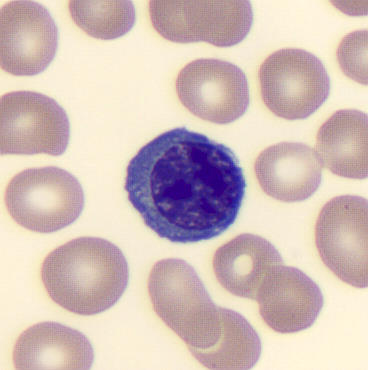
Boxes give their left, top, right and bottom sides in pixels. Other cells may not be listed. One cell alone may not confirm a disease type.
Peripheral blood smear.
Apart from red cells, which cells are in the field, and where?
Erythroblast: left=123, top=123, right=250, bottom=247